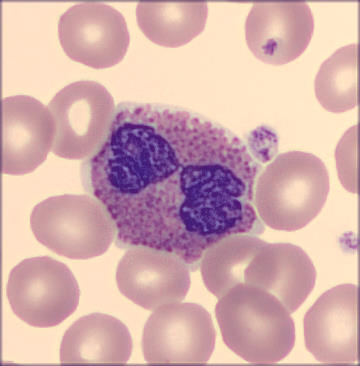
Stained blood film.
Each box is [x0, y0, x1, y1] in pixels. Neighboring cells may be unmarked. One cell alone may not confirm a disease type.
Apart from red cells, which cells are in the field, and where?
Eosinophil: [88, 100, 257, 266]